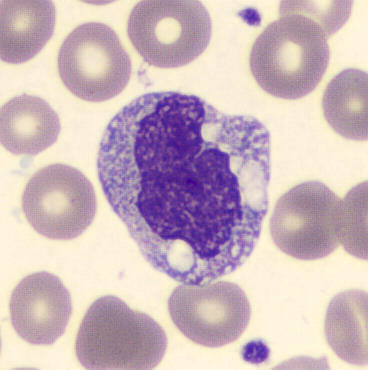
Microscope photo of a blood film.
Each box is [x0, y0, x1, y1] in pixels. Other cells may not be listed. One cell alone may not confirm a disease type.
Monocyte: [94, 88, 267, 287]